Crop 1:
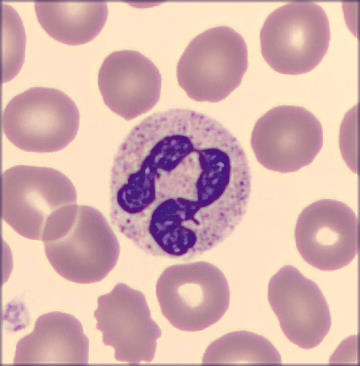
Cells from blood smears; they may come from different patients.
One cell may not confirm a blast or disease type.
Neutrophil.
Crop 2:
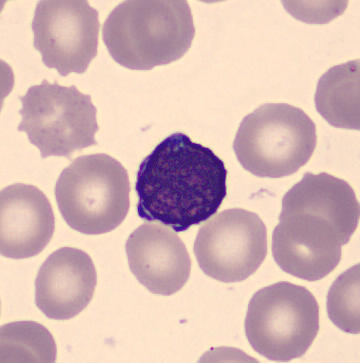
Lymphocyte.
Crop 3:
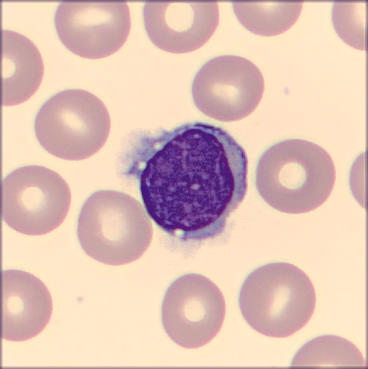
Chronic lymphocytic leukemia cell.